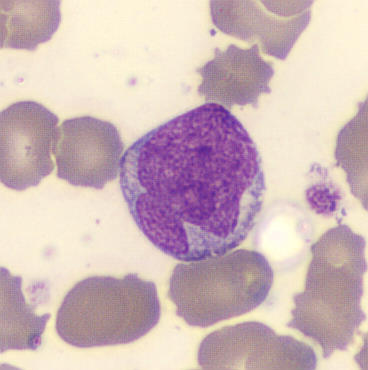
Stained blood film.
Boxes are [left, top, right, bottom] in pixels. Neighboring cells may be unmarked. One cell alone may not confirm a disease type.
Monoblast: [116, 101, 269, 264]